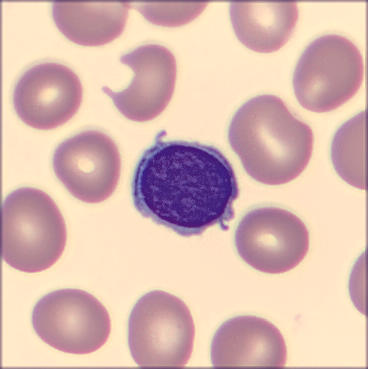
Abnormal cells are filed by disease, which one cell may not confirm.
Stained blood film.
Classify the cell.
Lymphocyte.